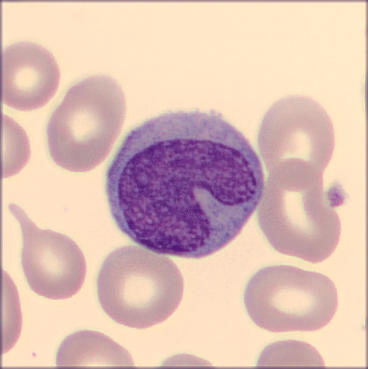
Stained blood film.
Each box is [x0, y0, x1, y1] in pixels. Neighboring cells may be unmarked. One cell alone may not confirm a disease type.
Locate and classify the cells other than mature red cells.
Monocyte: [105, 107, 265, 259]